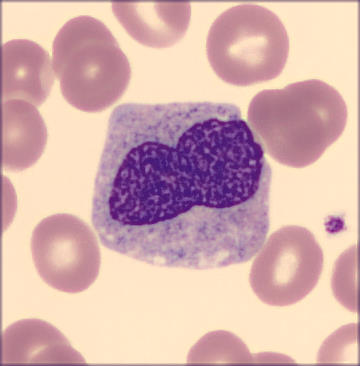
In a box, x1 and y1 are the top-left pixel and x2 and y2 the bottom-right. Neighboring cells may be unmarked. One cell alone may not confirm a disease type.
Stained blood film.
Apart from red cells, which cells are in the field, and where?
Metamyelocyte: x1=87 y1=97 x2=273 y2=272